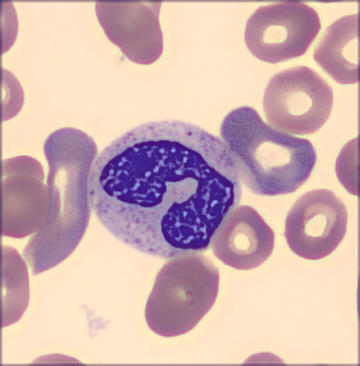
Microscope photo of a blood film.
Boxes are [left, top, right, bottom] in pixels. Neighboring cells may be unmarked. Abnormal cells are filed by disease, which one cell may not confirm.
Neutrophil: [88, 118, 240, 260]